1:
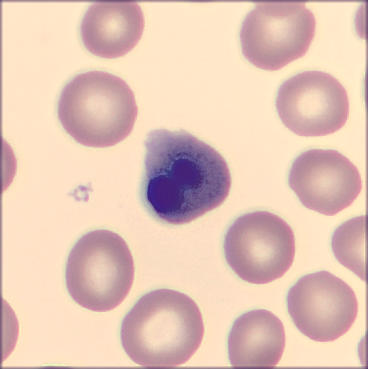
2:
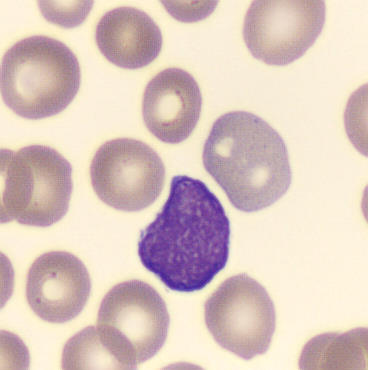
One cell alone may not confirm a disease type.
Separate pictures from peripheral blood smears.
1: erythroblast
2: lymphoblast